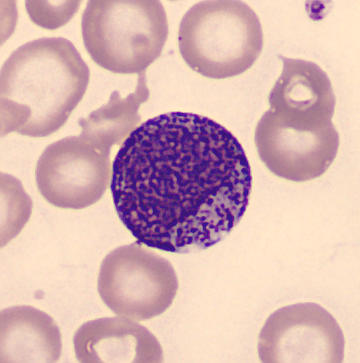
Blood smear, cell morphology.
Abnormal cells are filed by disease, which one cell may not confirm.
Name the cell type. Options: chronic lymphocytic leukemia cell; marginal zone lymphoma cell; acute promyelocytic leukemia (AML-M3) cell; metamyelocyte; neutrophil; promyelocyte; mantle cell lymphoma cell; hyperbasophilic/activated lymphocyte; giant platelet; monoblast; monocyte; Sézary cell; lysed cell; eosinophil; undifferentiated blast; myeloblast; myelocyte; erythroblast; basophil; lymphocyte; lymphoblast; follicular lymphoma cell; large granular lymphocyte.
The cell is a myelocyte.